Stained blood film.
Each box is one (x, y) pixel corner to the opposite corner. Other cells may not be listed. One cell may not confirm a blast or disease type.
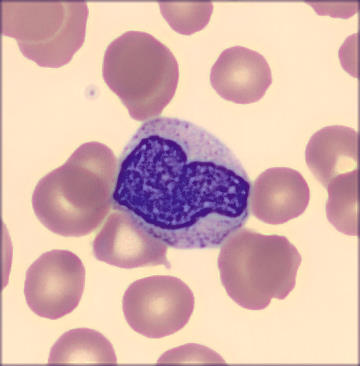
Metamyelocyte: (110, 116) to (252, 251)